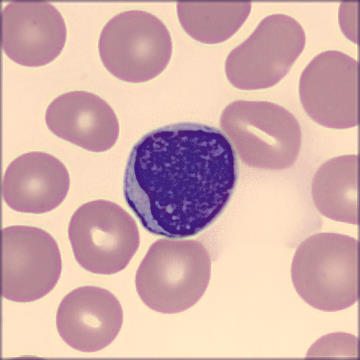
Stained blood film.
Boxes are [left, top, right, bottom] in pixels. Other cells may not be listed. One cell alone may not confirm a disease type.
Chronic lymphocytic leukemia cell: [123, 121, 238, 237]